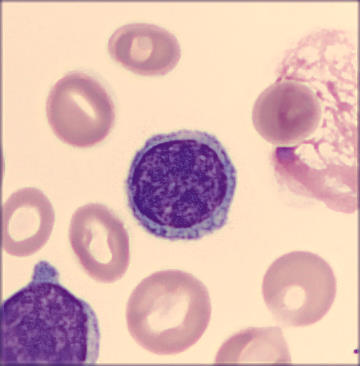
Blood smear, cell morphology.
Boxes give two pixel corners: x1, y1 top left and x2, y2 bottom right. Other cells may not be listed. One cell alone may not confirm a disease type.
Chronic lymphocytic leukemia cell: x1=124 y1=126 x2=238 y2=243
Lysed cell: x1=251 y1=36 x2=360 y2=211